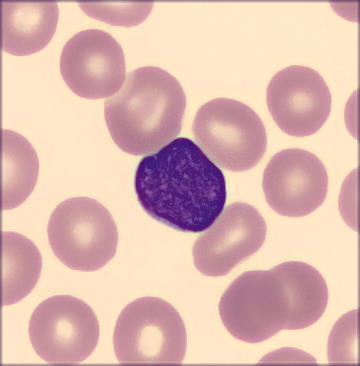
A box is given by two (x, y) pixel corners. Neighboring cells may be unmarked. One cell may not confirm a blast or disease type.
Blood smear, cell morphology.
Follicular lymphoma cell: (131, 135)-(227, 233)